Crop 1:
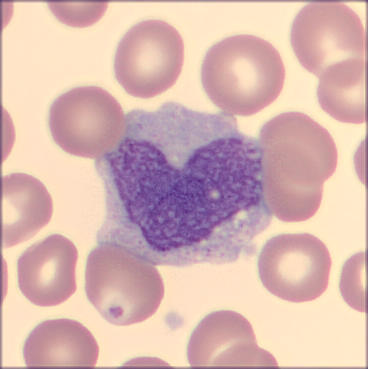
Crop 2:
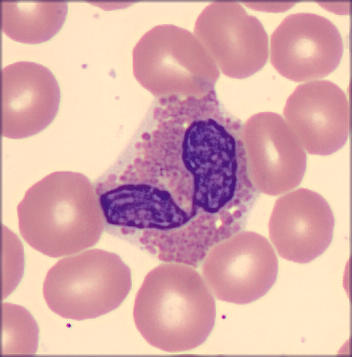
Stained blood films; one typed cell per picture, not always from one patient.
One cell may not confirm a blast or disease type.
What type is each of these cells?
Crop 1: monocyte
Crop 2: eosinophil